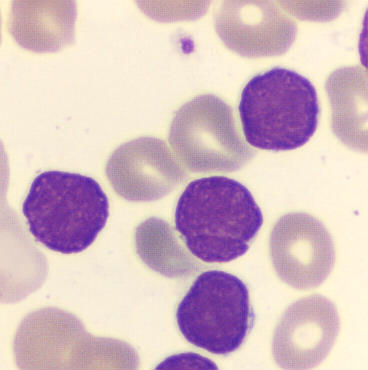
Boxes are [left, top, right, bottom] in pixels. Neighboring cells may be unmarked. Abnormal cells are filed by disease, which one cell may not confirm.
Microscope photo of a blood film.
Follicular lymphoma cell: [20, 167, 109, 253]
Follicular lymphoma cell: [173, 174, 265, 263]
Follicular lymphoma cell: [173, 265, 257, 354]
Follicular lymphoma cell: [235, 64, 321, 151]
4 cells are marked: follicular lymphoma cell (4).